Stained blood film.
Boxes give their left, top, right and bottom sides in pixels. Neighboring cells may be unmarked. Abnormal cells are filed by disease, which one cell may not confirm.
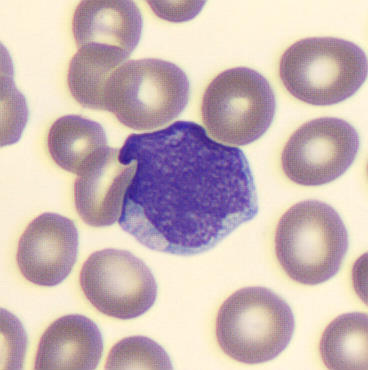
left=112, top=118, right=261, bottom=260: myeloblast